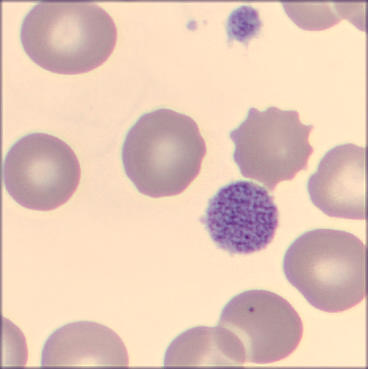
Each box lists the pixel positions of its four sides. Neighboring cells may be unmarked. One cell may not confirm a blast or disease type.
Microscope photo of a blood film.
Giant platelet: left=201, top=178, right=279, bottom=254